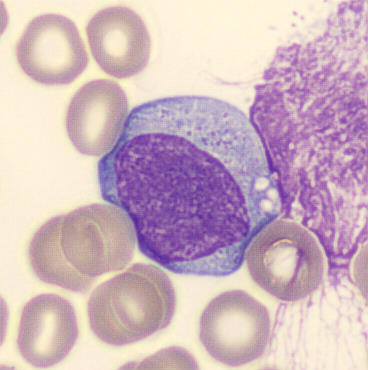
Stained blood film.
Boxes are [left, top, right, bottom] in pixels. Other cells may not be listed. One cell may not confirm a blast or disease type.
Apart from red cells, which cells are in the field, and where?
Hyperbasophilic/activated lymphocyte: [95, 93, 279, 279]
Lysed cell: [263, 19, 368, 251]